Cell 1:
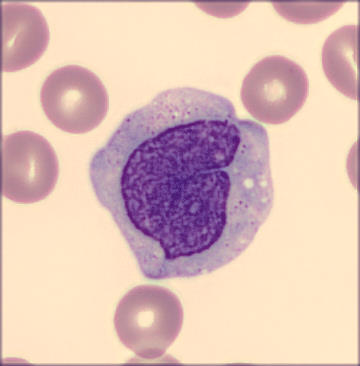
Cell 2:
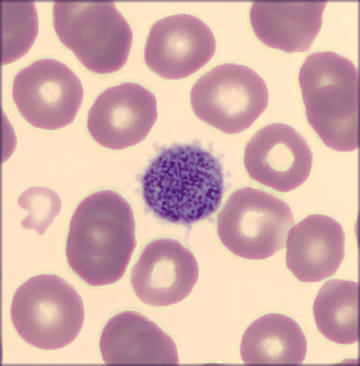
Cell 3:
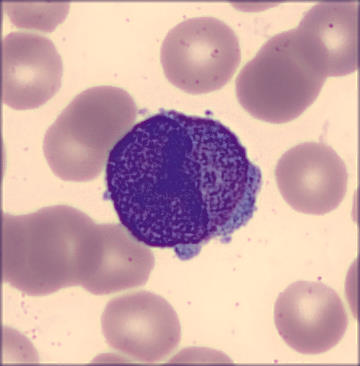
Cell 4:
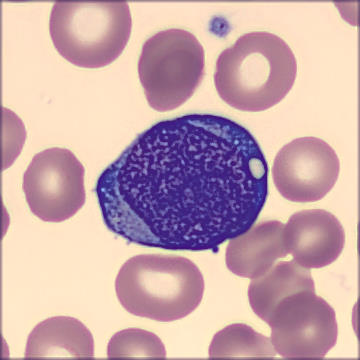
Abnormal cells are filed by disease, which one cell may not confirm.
Separate pictures from peripheral blood smears.
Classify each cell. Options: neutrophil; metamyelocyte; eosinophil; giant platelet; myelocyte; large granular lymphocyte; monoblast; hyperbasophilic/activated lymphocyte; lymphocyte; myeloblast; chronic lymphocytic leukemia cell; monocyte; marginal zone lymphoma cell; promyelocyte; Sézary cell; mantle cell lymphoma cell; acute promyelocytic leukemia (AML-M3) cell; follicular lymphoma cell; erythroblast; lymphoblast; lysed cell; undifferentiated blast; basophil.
Cell 1: monocyte
Cell 2: giant platelet
Cell 3: acute promyelocytic leukemia (AML-M3) cell
Cell 4: lymphoblast